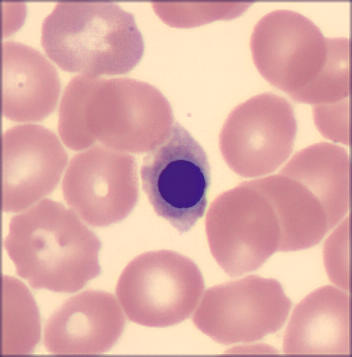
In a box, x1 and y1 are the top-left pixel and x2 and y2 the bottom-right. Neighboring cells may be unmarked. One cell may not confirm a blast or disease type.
Blood smear, cell morphology.
Erythroblast: x1=141 y1=120 x2=212 y2=233